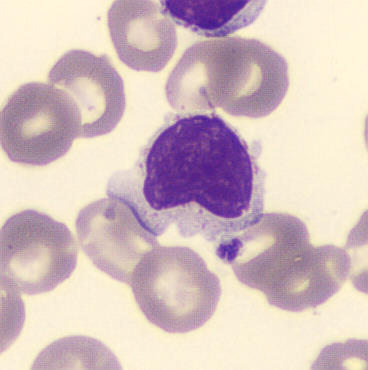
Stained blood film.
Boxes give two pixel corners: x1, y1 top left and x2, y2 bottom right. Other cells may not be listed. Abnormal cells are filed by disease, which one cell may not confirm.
x1=117 y1=82 x2=247 y2=212: lymphocyte